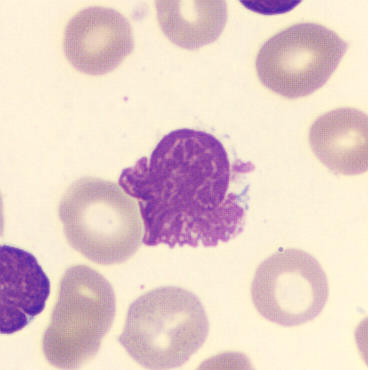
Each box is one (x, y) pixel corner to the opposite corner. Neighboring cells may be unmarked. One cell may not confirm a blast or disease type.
Stained blood film.
Lysed cell: (119, 125) to (254, 252)